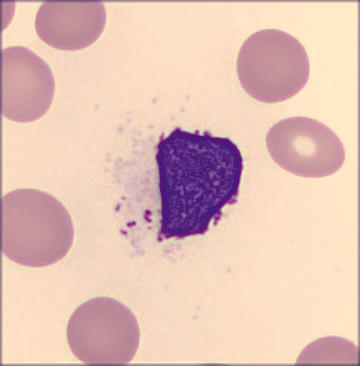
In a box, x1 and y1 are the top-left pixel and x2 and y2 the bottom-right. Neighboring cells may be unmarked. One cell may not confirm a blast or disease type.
Microscope photo of a blood film.
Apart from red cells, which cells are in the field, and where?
Lysed cell: x1=152 y1=125 x2=243 y2=240